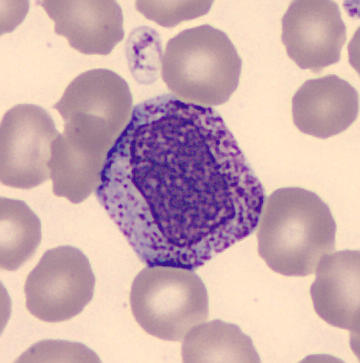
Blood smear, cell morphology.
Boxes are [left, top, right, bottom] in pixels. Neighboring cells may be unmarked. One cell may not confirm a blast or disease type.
Myelocyte: [95, 94, 264, 272]